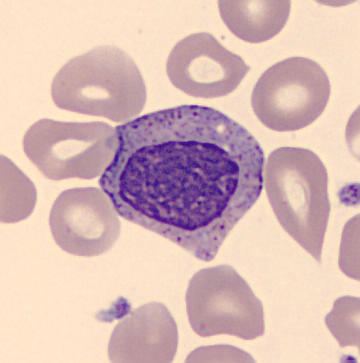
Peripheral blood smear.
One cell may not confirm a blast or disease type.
Classified as a myelocyte.